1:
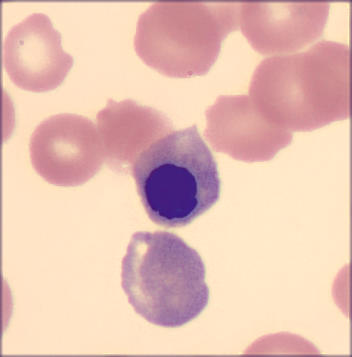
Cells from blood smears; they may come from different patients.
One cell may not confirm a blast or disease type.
Erythroblast.
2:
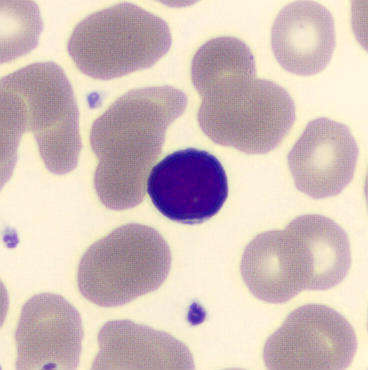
Chronic lymphocytic leukemia cell.
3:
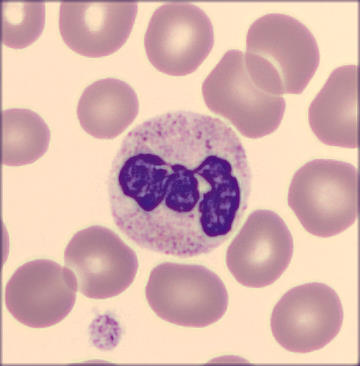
Neutrophil.
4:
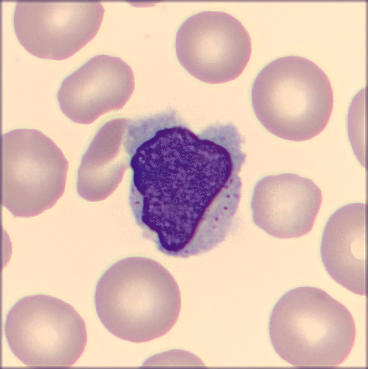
Large granular lymphocyte.
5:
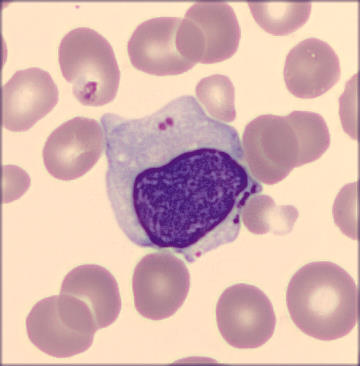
Large granular lymphocyte.
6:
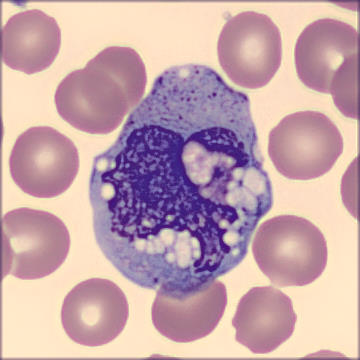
Monocyte.